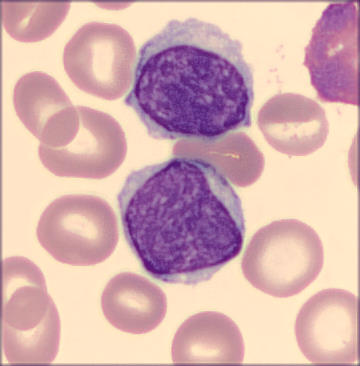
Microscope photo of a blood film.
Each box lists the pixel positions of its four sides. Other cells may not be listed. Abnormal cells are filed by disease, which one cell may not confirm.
Chronic lymphocytic leukemia cell: left=129, top=16, right=253, bottom=143